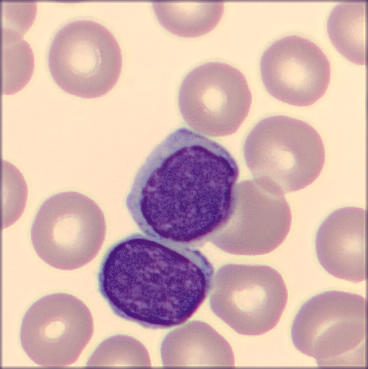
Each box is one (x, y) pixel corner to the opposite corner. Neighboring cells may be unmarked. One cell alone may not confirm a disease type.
Stained blood film.
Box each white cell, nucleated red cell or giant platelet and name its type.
Chronic lymphocytic leukemia cell: (98, 232) to (213, 329)
Chronic lymphocytic leukemia cell: (126, 126) to (239, 245)